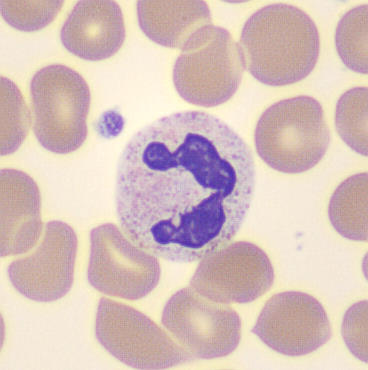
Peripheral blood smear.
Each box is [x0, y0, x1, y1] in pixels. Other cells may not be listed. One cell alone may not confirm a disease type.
[113, 108, 257, 265]: neutrophil